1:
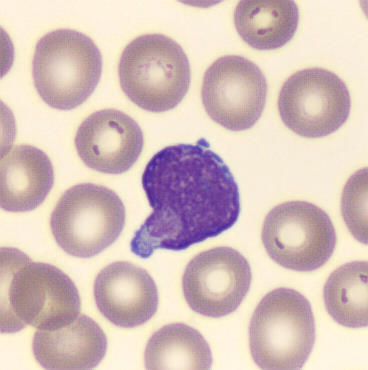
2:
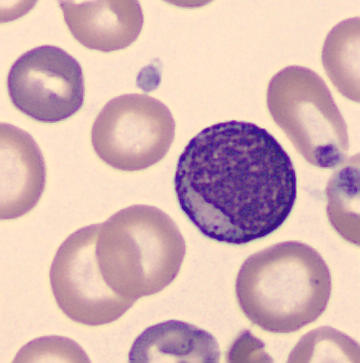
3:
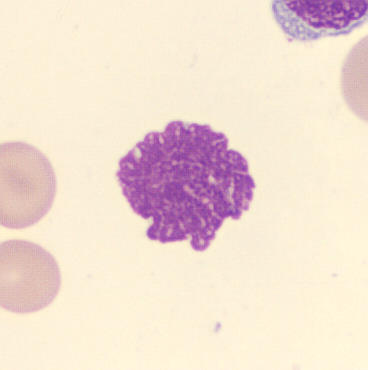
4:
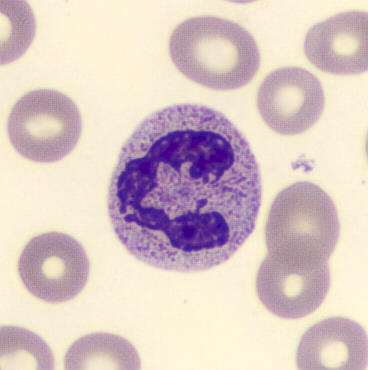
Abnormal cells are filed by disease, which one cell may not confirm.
Stained blood films; one typed cell per picture, not always from one patient.
1: lymphoblast
2: myelocyte
3: lysed cell
4: neutrophil